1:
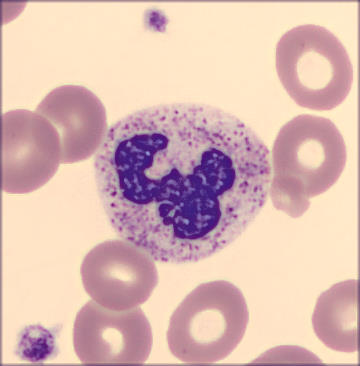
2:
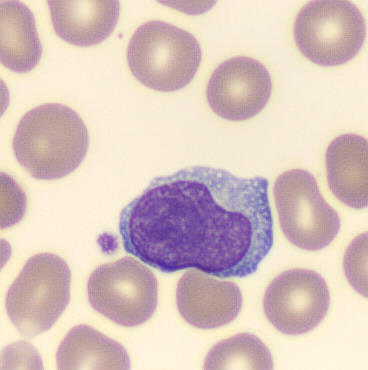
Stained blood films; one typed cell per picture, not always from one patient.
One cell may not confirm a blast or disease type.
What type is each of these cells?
1: neutrophil
2: hyperbasophilic/activated lymphocyte